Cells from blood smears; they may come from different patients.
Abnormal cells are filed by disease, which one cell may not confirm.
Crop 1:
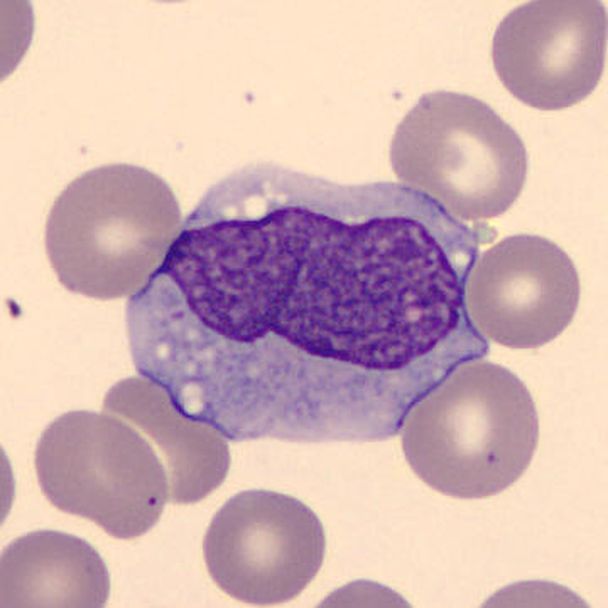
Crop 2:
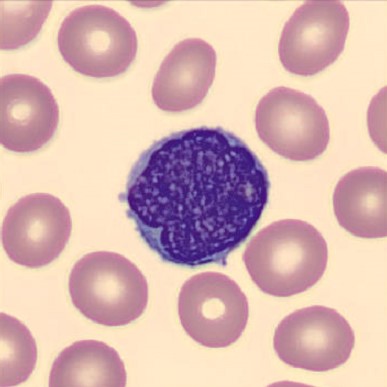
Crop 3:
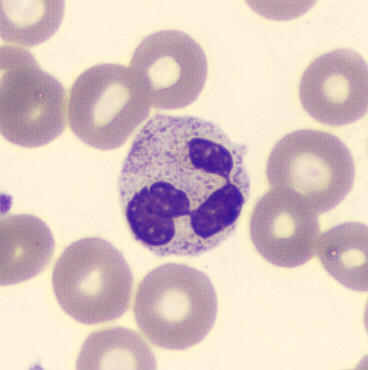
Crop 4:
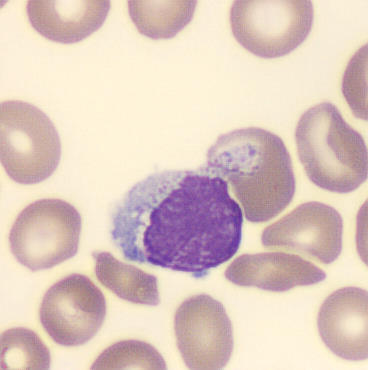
Crop 1: monocyte
Crop 2: mantle cell lymphoma cell
Crop 3: neutrophil
Crop 4: large granular lymphocyte